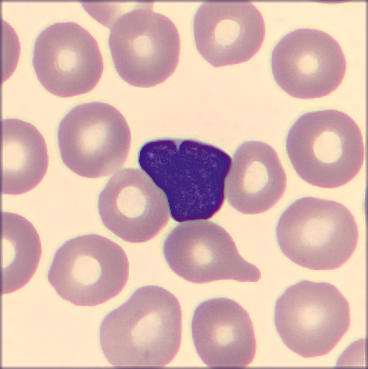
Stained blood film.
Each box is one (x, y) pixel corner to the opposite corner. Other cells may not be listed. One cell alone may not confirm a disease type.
(136, 134) to (232, 221): follicular lymphoma cell